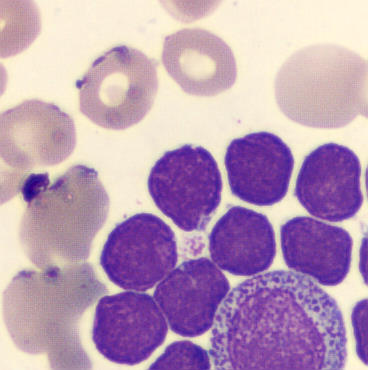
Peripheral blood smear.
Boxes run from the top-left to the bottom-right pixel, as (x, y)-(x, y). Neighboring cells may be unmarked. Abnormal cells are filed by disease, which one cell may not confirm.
6 cells are marked: follicular lymphoma cell (5) and myelocyte (1).
(84, 278)-(164, 354): follicular lymphoma cell
(139, 139)-(224, 214): follicular lymphoma cell
(194, 204)-(279, 267): follicular lymphoma cell
(213, 291)-(336, 370): myelocyte
(214, 122)-(296, 199): follicular lymphoma cell
(286, 126)-(363, 216): follicular lymphoma cell